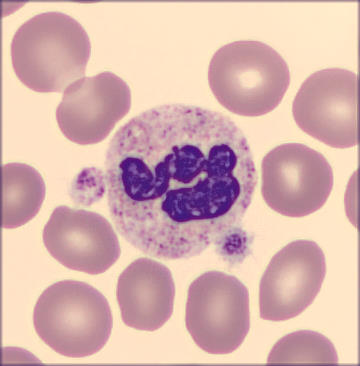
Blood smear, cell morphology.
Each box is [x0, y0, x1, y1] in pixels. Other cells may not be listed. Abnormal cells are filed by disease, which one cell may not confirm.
Neutrophil: [104, 101, 257, 259]